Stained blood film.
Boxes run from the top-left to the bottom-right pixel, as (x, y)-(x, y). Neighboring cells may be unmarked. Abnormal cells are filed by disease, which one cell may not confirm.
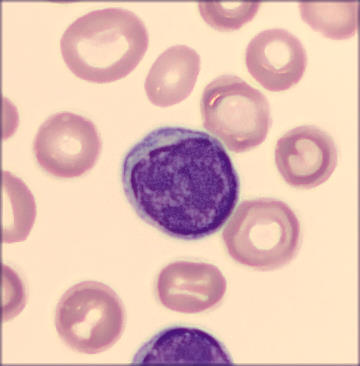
(120, 123)-(240, 240): chronic lymphocytic leukemia cell